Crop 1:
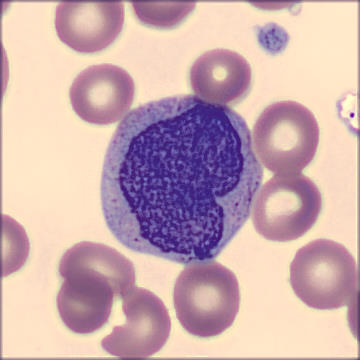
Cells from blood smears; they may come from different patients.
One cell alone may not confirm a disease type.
Acute promyelocytic leukemia (AML-M3) cell.
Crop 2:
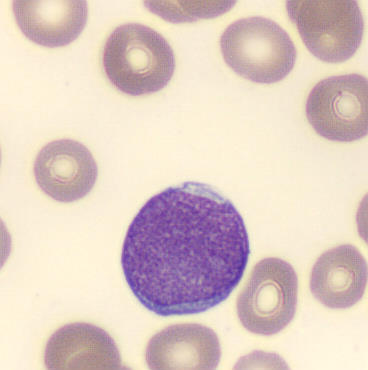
Undifferentiated blast.
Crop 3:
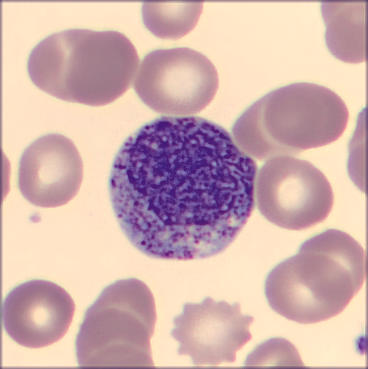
Myelocyte.
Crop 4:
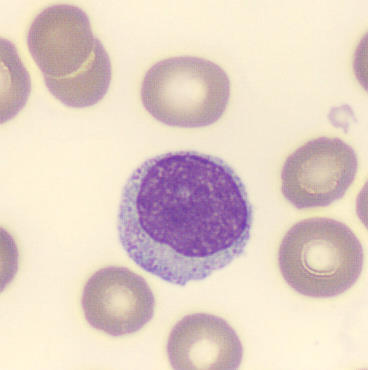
Large granular lymphocyte.
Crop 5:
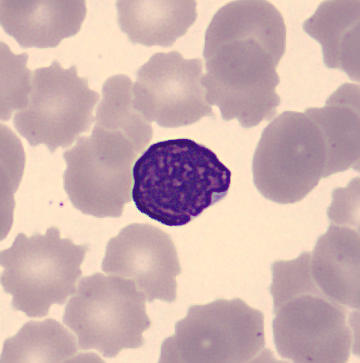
Follicular lymphoma cell.
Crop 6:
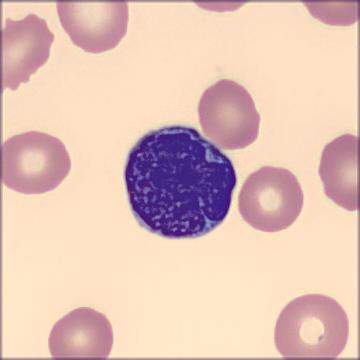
Undifferentiated blast.